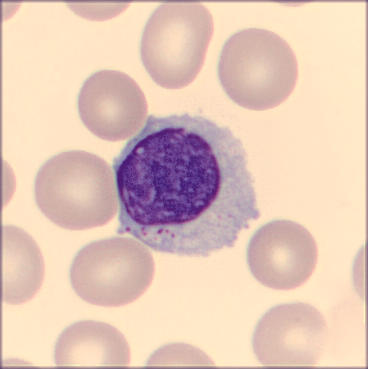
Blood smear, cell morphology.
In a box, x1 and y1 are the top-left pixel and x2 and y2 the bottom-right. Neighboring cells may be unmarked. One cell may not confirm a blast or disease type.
x1=110 y1=112 x2=256 y2=259: large granular lymphocyte